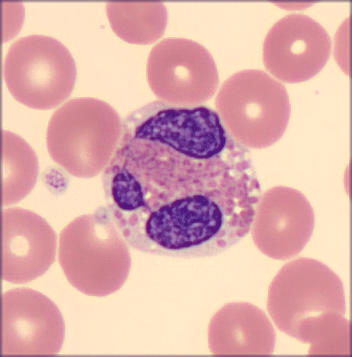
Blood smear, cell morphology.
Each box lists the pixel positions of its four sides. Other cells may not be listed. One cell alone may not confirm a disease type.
left=101, top=100, right=260, bottom=261: eosinophil